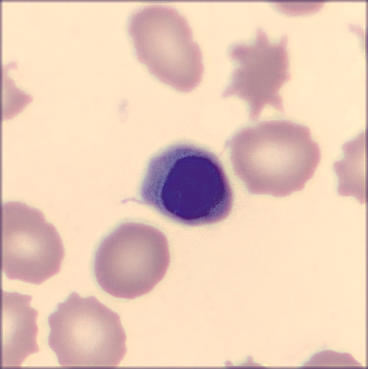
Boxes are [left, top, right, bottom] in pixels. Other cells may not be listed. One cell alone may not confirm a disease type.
Microscope photo of a blood film.
Erythroblast: [138, 140, 232, 226]